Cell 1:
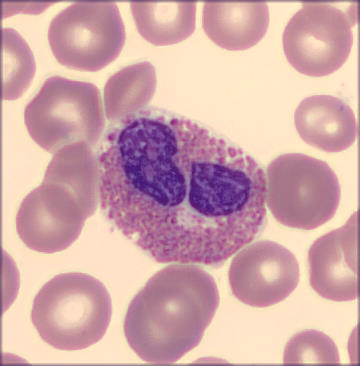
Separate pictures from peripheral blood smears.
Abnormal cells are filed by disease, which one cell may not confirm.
Eosinophil.
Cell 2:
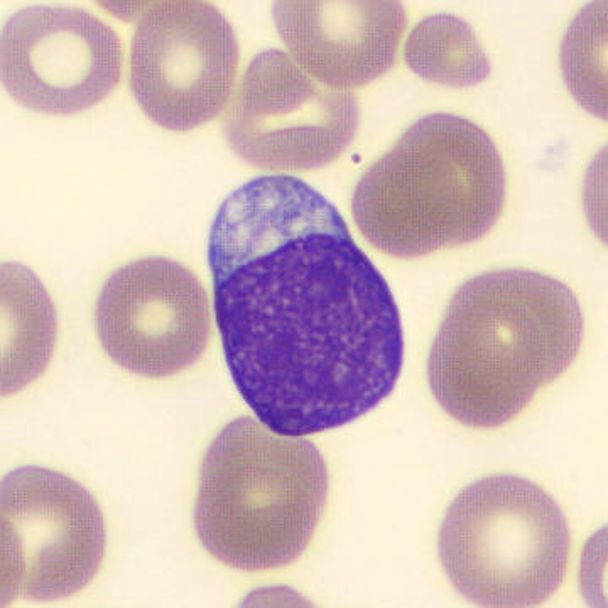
Myeloblast.
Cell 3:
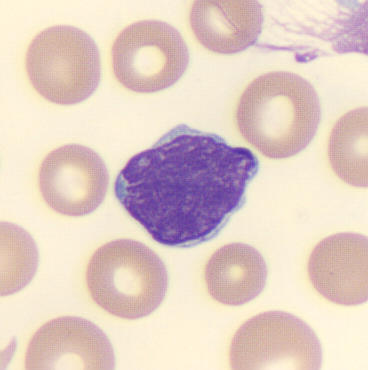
Lymphoblast.
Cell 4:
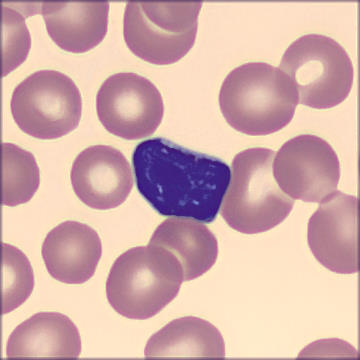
Chronic lymphocytic leukemia cell.
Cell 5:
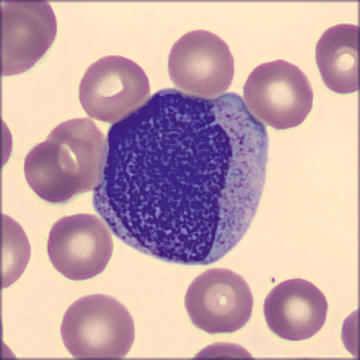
Acute promyelocytic leukemia (AML-M3) cell.
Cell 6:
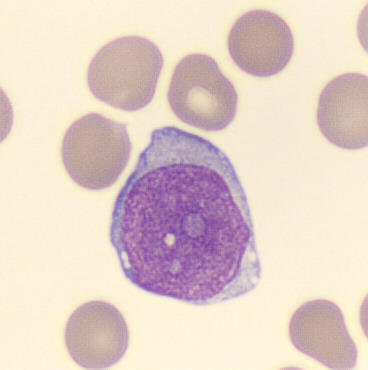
Undifferentiated blast.
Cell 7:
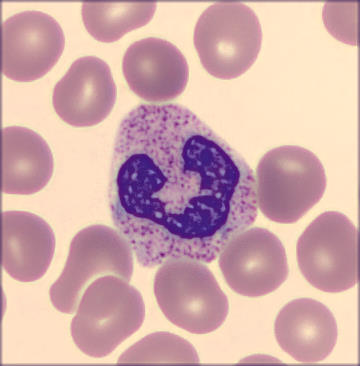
Neutrophil.
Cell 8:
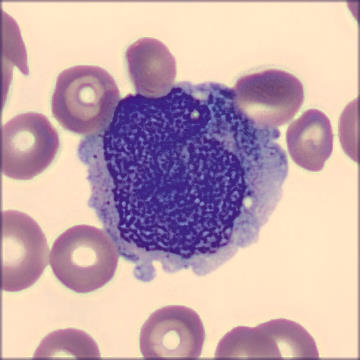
Acute promyelocytic leukemia (AML-M3) cell.